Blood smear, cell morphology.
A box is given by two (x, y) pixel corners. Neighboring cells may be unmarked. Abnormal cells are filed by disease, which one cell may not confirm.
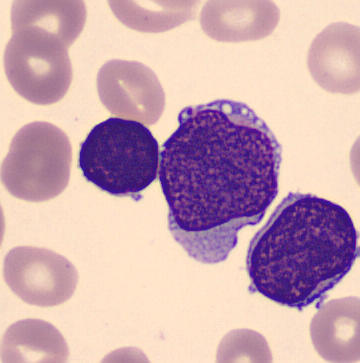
Lymphoblast: (157, 98)-(283, 265)
Lymphoblast: (244, 191)-(356, 310)